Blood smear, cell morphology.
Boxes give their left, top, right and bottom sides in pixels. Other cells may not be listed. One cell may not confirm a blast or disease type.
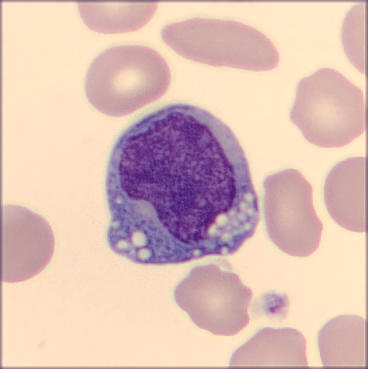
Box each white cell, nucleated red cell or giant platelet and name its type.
Monocyte: left=102, top=101, right=258, bottom=267